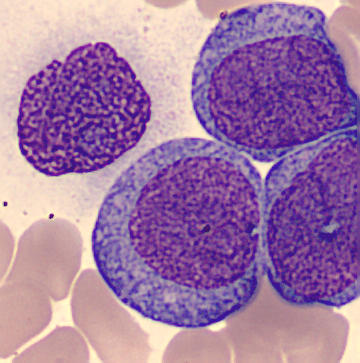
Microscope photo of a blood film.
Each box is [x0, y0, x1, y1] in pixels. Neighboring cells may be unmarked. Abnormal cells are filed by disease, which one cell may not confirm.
Monoblast: [89, 135, 270, 327]
Monoblast: [183, 2, 354, 130]